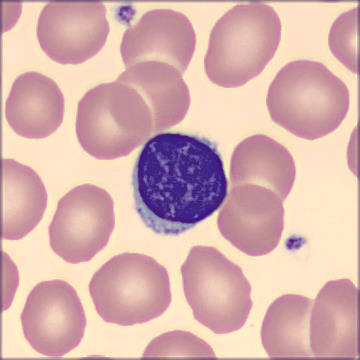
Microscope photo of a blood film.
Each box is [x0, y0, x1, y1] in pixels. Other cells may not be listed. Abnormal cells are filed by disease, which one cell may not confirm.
[130, 130, 229, 236]: chronic lymphocytic leukemia cell